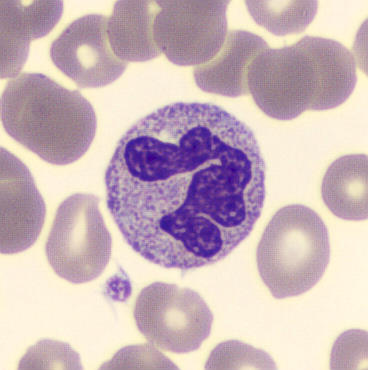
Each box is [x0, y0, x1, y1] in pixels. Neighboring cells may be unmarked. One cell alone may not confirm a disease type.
Peripheral blood smear.
[102, 99, 269, 274]: neutrophil